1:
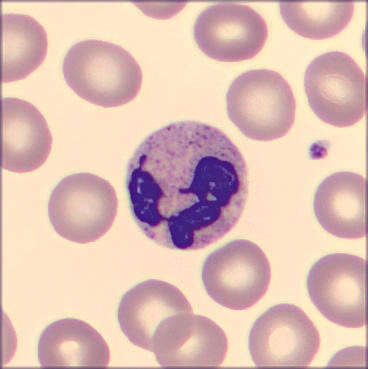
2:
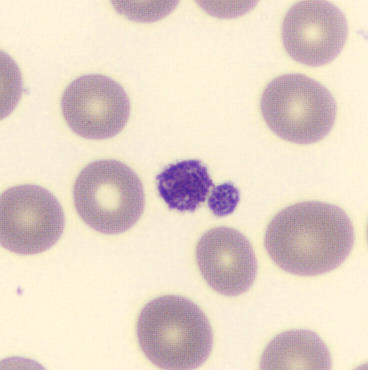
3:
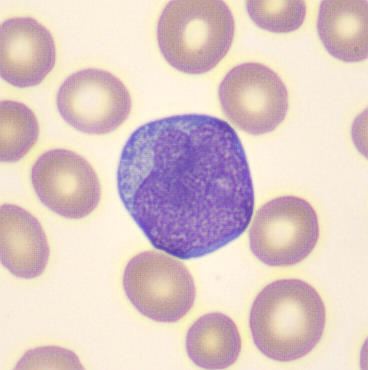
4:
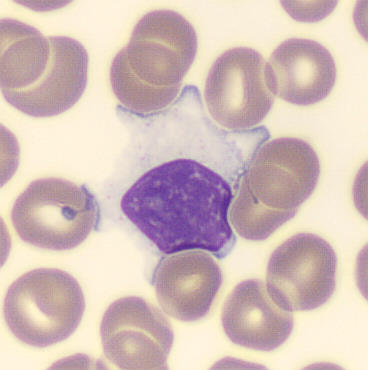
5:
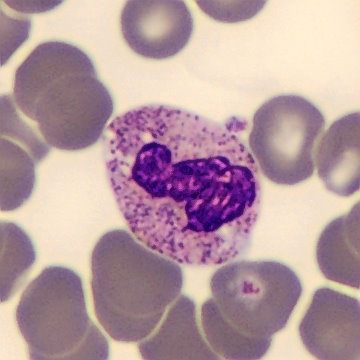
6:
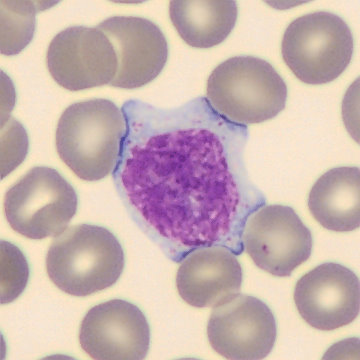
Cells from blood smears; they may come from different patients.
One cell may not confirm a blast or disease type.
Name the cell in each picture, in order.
1: neutrophil
2: giant platelet
3: myeloblast
4: hyperbasophilic/activated lymphocyte
5: neutrophil
6: hyperbasophilic/activated lymphocyte